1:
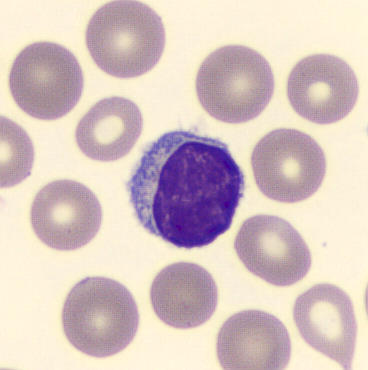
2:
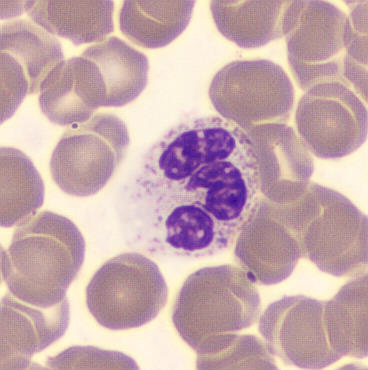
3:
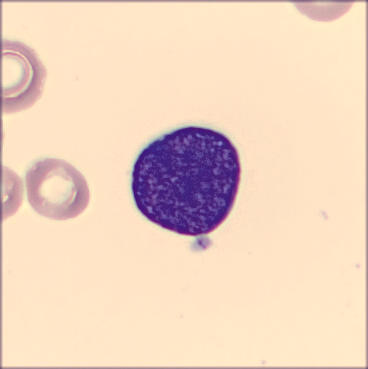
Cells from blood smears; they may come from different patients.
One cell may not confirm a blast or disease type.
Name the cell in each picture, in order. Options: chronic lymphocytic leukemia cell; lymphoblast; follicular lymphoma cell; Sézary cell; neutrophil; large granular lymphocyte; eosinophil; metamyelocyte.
1: chronic lymphocytic leukemia cell
2: neutrophil
3: lymphoblast